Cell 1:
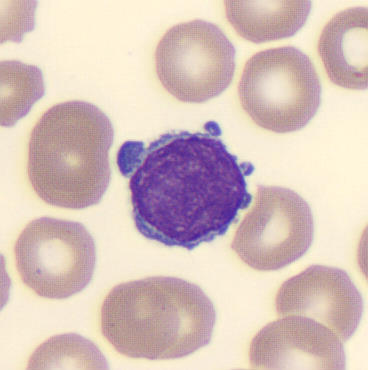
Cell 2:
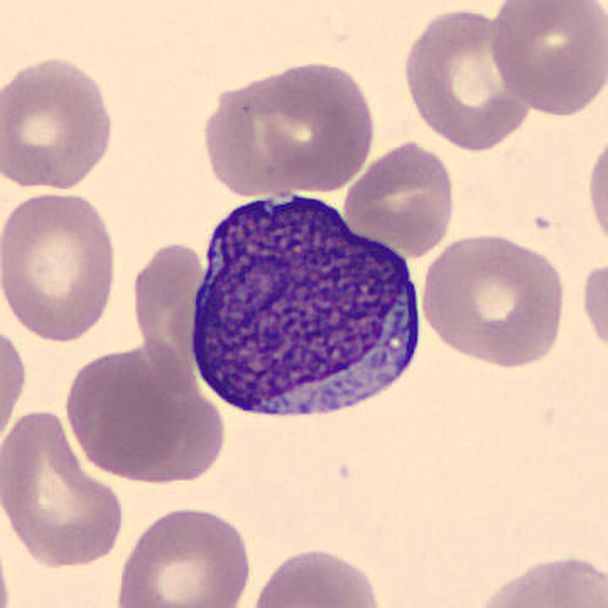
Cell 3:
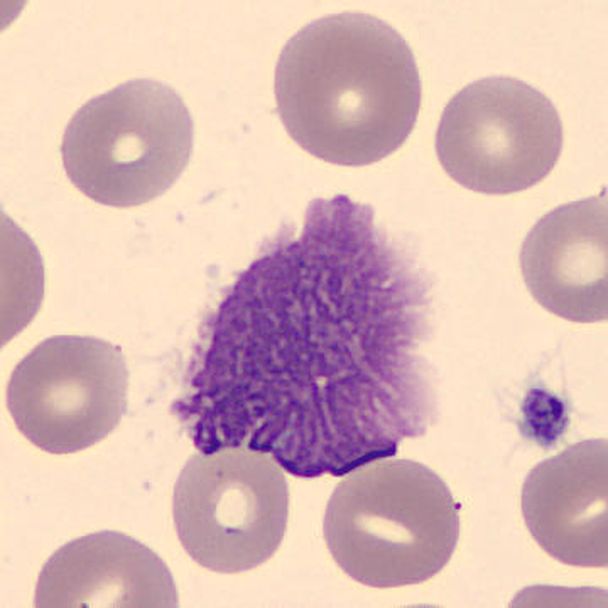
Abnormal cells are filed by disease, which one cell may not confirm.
Separate pictures from peripheral blood smears.
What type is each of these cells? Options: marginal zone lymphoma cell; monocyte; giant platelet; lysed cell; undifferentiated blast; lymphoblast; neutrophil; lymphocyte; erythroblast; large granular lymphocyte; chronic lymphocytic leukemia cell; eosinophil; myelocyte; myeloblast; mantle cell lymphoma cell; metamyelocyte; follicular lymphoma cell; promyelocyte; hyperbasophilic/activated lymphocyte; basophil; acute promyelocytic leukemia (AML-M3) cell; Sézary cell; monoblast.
Cell 1: marginal zone lymphoma cell
Cell 2: myeloblast
Cell 3: lysed cell